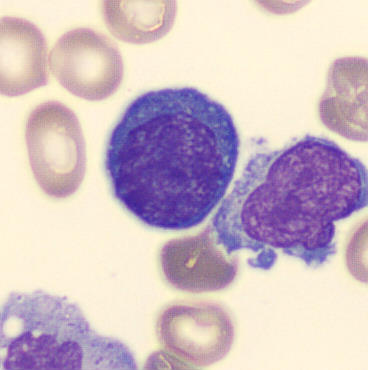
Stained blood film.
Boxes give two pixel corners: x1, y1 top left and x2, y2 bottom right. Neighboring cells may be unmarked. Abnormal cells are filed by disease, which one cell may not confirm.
x1=100 y1=81 x2=242 y2=233: hyperbasophilic/activated lymphocyte
x1=233 y1=128 x2=356 y2=256: lymphocyte